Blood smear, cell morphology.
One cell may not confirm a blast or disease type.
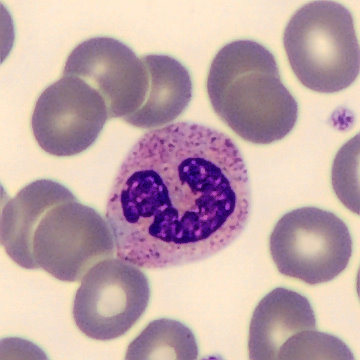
The cell is a neutrophil.